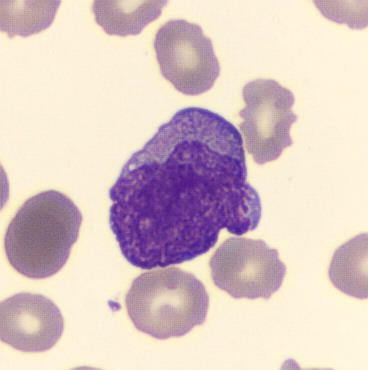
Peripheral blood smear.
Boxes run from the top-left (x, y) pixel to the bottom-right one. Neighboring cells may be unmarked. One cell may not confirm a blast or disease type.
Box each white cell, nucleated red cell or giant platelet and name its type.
Acute promyelocytic leukemia (AML-M3) cell: (105, 106) to (260, 269)